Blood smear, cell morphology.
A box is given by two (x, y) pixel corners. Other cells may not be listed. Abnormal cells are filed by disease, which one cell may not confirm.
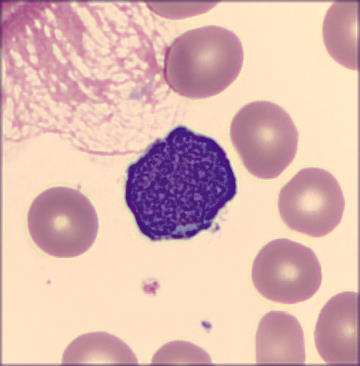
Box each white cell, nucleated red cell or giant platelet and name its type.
Lymphoblast: (123, 125)-(237, 242)